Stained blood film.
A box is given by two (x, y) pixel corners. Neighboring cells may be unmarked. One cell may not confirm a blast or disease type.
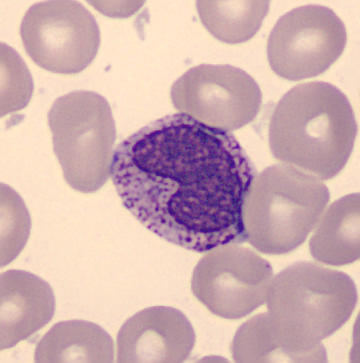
Metamyelocyte: (109, 111)-(255, 255)